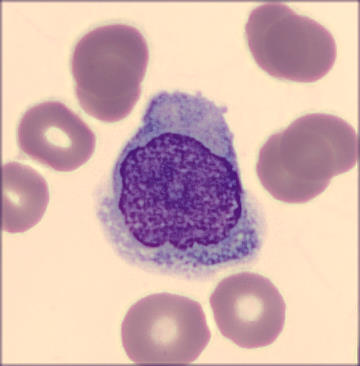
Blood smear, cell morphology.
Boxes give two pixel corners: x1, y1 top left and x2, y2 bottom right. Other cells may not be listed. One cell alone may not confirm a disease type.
x1=93 y1=88 x2=259 y2=284: monocyte